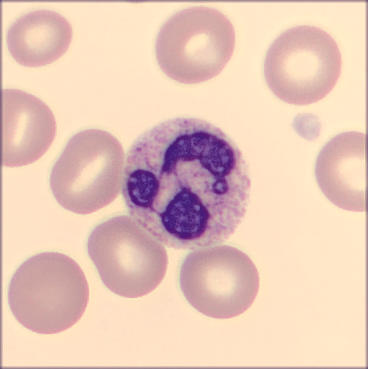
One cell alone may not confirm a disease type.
Peripheral blood smear.
Neutrophil.